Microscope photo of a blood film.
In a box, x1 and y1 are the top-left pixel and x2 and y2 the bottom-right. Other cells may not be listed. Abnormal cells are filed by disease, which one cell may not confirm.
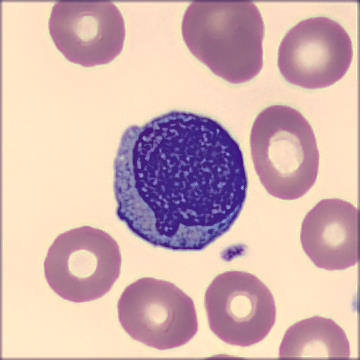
Myeloblast: x1=112 y1=107 x2=249 y2=251